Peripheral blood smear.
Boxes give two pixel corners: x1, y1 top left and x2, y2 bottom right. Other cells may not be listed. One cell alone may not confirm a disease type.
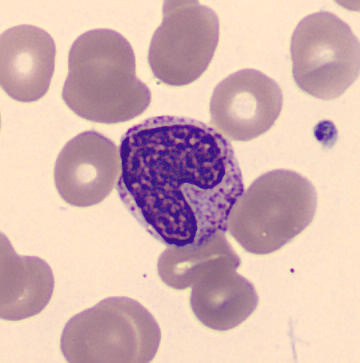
x1=116 y1=114 x2=243 y2=253: metamyelocyte